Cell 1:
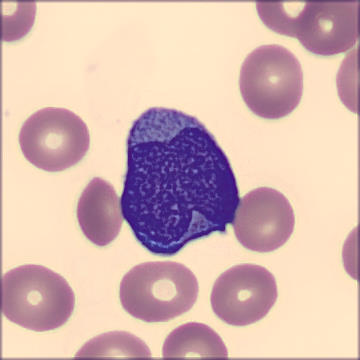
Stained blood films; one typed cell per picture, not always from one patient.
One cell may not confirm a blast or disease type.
Acute promyelocytic leukemia (AML-M3) cell.
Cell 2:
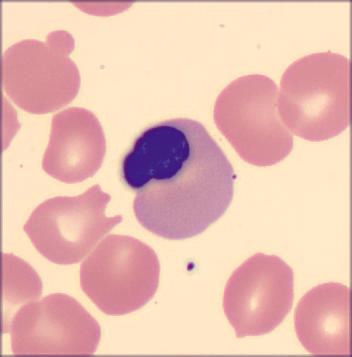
Erythroblast.